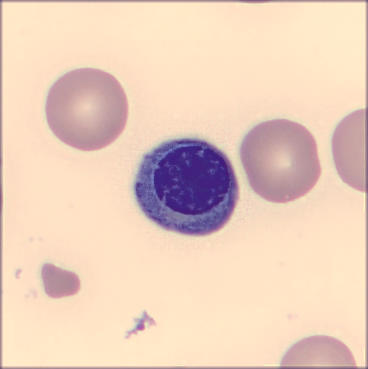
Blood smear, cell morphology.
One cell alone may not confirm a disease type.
Classified as an erythroblast.